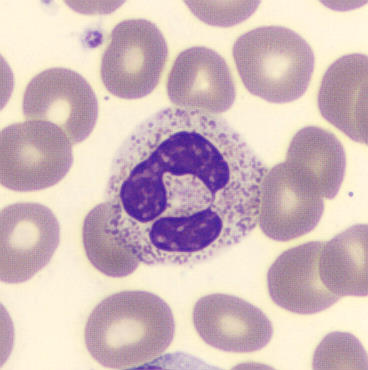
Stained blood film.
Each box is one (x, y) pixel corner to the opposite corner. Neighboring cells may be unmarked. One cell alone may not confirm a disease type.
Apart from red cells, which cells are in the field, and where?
Neutrophil: (103, 106) to (265, 268)